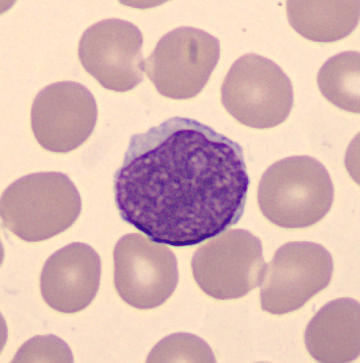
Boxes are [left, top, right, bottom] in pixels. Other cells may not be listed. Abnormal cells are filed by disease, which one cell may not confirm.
Peripheral blood smear.
Mantle cell lymphoma cell: [113, 114, 250, 248]